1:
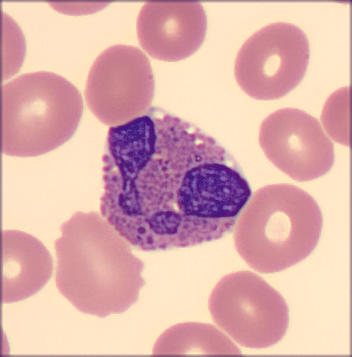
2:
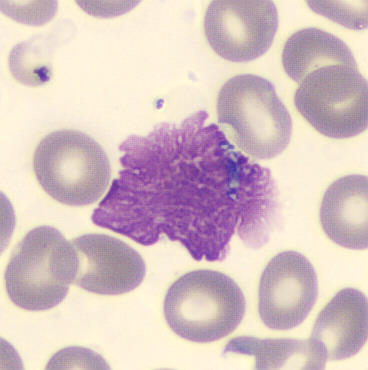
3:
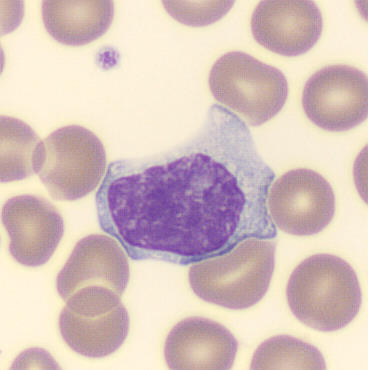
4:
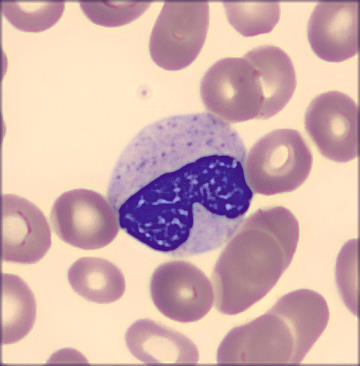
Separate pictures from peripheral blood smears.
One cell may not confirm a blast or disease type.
1: eosinophil
2: lysed cell
3: hyperbasophilic/activated lymphocyte
4: metamyelocyte